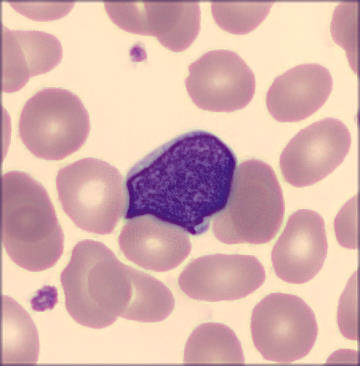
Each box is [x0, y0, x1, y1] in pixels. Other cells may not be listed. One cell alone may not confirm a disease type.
Peripheral blood smear.
Lymphoblast: [122, 127, 237, 236]